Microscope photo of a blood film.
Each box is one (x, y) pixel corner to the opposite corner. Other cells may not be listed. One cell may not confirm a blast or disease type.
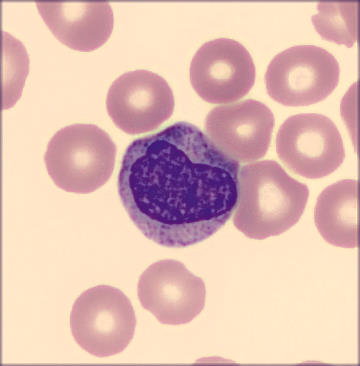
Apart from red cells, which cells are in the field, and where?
Metamyelocyte: (116, 121) to (240, 249)